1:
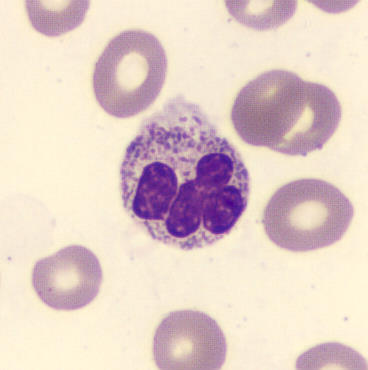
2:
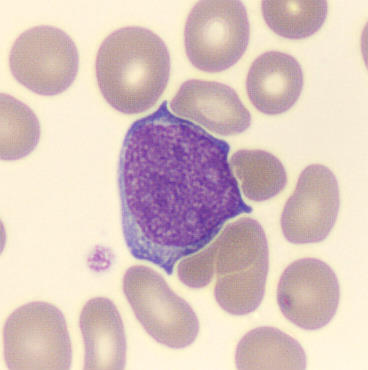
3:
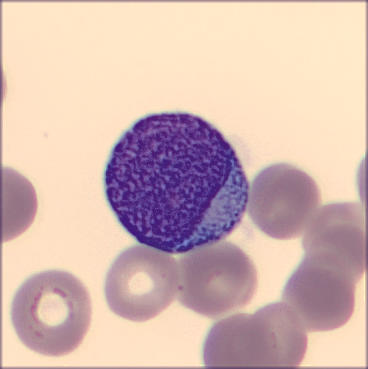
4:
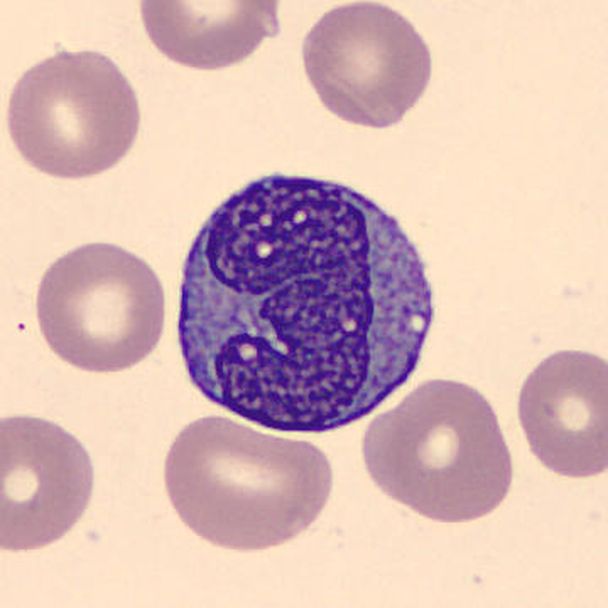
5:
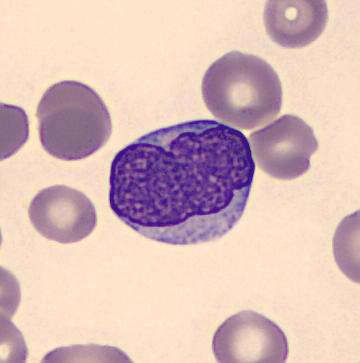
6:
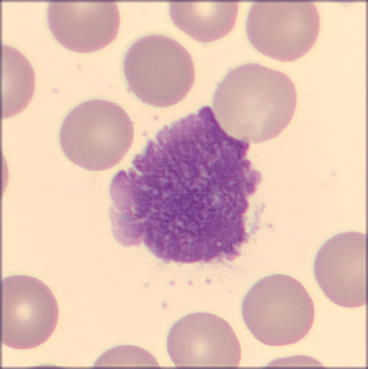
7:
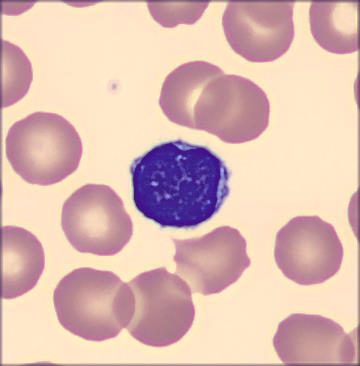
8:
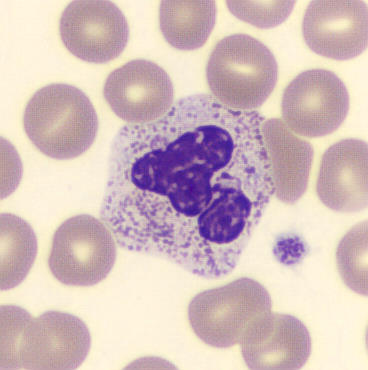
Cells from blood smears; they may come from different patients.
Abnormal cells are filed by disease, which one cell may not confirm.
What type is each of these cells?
1: neutrophil
2: undifferentiated blast
3: myeloblast
4: monocyte
5: lymphoblast
6: lysed cell
7: follicular lymphoma cell
8: neutrophil